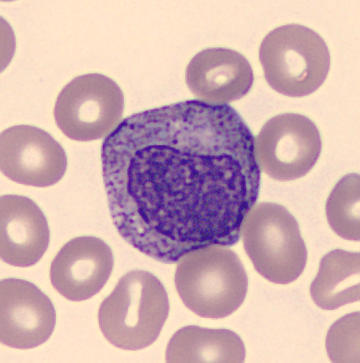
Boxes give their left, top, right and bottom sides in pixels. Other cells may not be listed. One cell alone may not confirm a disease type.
Stained blood film.
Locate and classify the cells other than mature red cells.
Myelocyte: left=99, top=98, right=263, bottom=264